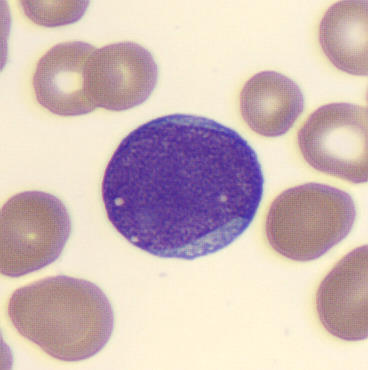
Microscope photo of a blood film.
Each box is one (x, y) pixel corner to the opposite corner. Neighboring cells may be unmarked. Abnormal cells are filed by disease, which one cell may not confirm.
Undifferentiated blast: (97, 109) to (267, 264)